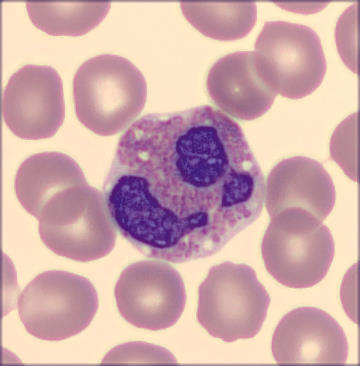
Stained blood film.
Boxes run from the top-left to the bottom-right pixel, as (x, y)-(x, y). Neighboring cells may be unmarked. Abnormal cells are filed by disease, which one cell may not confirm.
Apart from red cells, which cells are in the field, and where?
Eosinophil: (100, 105)-(266, 263)